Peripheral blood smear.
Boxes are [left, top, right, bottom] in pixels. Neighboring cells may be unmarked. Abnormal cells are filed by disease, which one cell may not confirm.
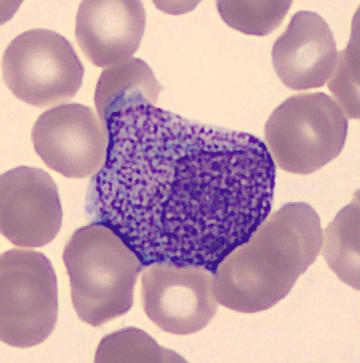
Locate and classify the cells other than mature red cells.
Promyelocyte: [83, 100, 278, 272]